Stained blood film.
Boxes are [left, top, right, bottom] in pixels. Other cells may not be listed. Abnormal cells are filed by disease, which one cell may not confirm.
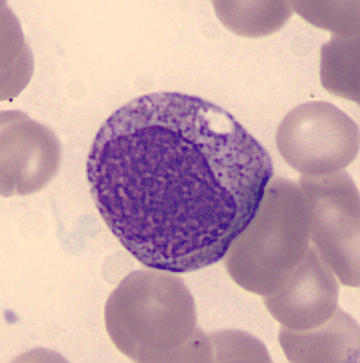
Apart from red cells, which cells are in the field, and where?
Promyelocyte: [84, 86, 270, 274]